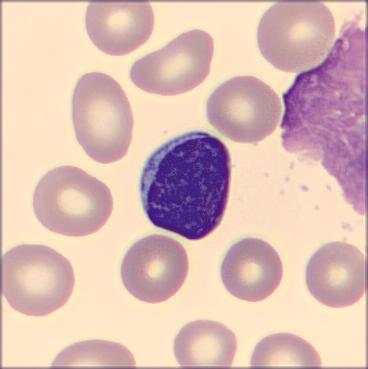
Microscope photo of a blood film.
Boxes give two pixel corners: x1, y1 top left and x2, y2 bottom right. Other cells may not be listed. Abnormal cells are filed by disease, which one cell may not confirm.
x1=137 y1=128 x2=232 y2=240: chronic lymphocytic leukemia cell
x1=287 y1=12 x2=368 y2=215: lysed cell